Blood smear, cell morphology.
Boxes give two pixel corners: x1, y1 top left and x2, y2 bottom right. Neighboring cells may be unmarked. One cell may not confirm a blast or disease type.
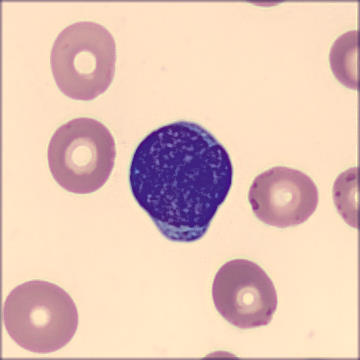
x1=127 y1=117 x2=235 y2=243: lymphoblast